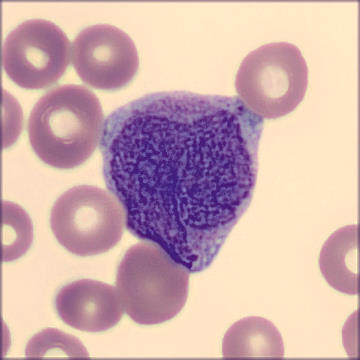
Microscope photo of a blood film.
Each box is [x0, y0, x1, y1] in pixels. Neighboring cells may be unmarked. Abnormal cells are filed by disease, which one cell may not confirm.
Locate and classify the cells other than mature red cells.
Acute promyelocytic leukemia (AML-M3) cell: [101, 90, 261, 273]